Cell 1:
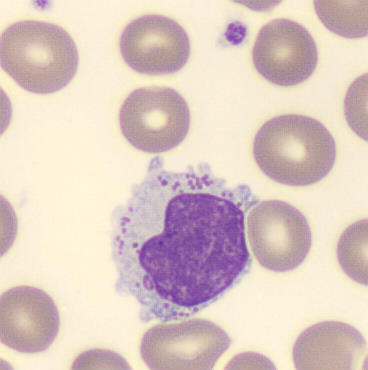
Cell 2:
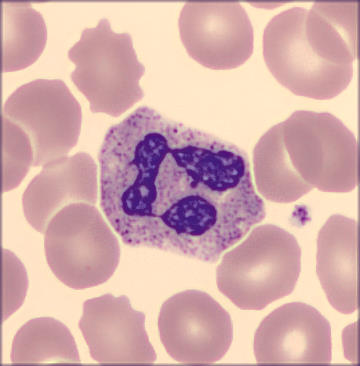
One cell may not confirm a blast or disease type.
Cells from blood smears; they may come from different patients.
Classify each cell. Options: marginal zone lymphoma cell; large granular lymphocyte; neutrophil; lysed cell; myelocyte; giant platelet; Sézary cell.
Cell 1: large granular lymphocyte
Cell 2: neutrophil